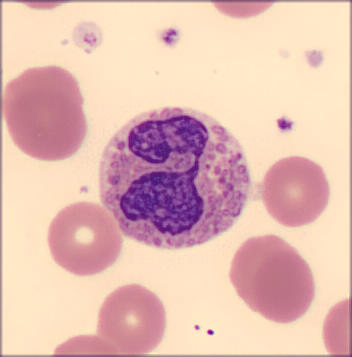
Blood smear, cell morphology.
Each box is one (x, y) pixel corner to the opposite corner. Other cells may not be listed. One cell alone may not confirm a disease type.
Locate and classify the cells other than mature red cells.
Eosinophil: (97, 102) to (250, 251)